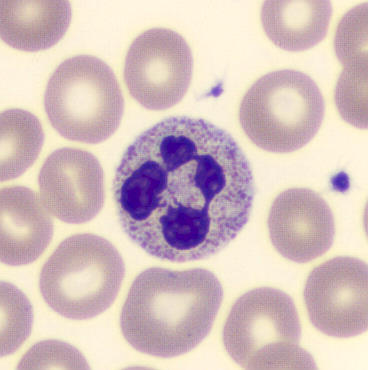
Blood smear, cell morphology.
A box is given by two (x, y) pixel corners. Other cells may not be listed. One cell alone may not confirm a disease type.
Neutrophil: (111, 115)-(258, 266)